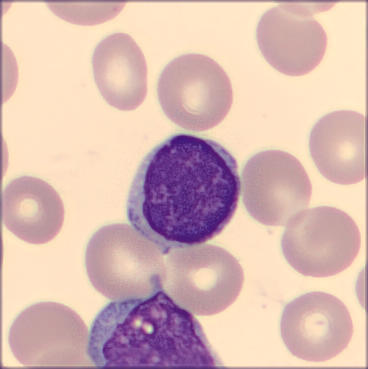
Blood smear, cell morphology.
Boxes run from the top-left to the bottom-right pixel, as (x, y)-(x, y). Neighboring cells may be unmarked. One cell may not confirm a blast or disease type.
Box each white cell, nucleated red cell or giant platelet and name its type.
Chronic lymphocytic leukemia cell: (83, 287)-(228, 369)
Chronic lymphocytic leukemia cell: (126, 132)-(240, 256)